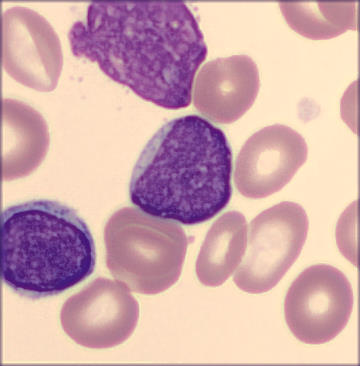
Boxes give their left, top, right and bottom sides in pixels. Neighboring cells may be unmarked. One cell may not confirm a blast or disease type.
Blood smear, cell morphology.
3 cells are marked: chronic lymphocytic leukemia cell (2) and lysed cell (1).
Chronic lymphocytic leukemia cell: left=0, top=197, right=96, bottom=298
Lysed cell: left=62, top=5, right=221, bottom=93
Chronic lymphocytic leukemia cell: left=127, top=114, right=234, bottom=225